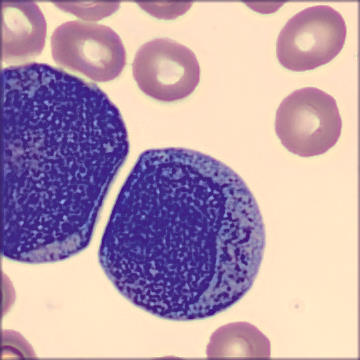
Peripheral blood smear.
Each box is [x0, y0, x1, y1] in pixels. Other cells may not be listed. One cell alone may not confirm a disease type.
Myeloblast: [0, 59, 114, 241]
Acute promyelocytic leukemia (AML-M3) cell: [96, 144, 265, 323]